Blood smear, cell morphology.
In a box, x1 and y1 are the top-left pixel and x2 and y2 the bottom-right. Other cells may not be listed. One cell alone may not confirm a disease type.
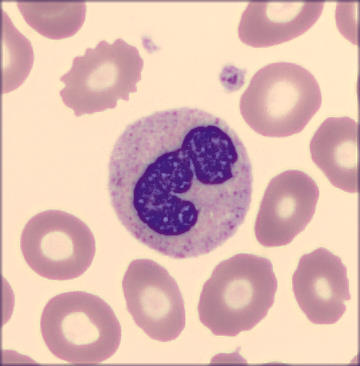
Neutrophil: x1=106 y1=104 x2=252 y2=258